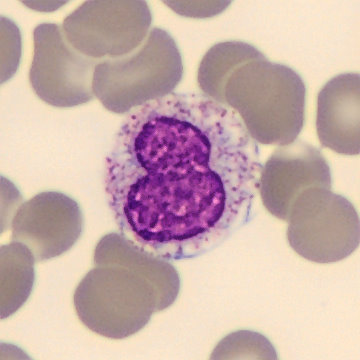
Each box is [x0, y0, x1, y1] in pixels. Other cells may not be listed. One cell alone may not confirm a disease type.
Peripheral blood smear.
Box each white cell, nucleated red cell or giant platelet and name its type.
Metamyelocyte: [100, 90, 255, 262]